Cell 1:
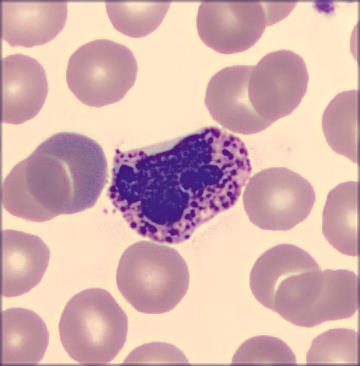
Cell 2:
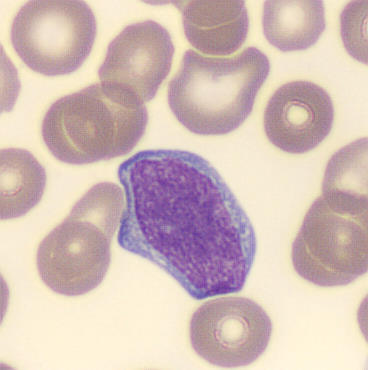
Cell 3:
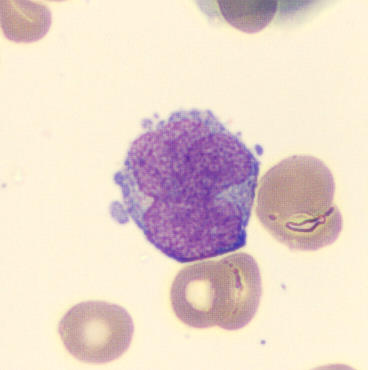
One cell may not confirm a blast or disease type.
Separate pictures from peripheral blood smears.
Cell 1: basophil
Cell 2: undifferentiated blast
Cell 3: acute promyelocytic leukemia (AML-M3) cell